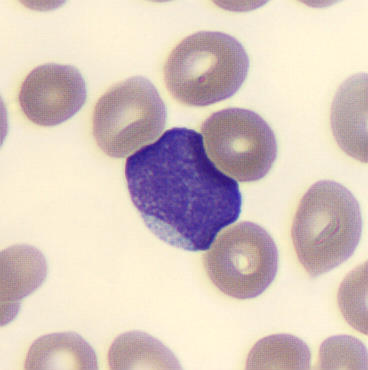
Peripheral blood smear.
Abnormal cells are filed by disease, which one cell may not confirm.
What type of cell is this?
Undifferentiated blast.